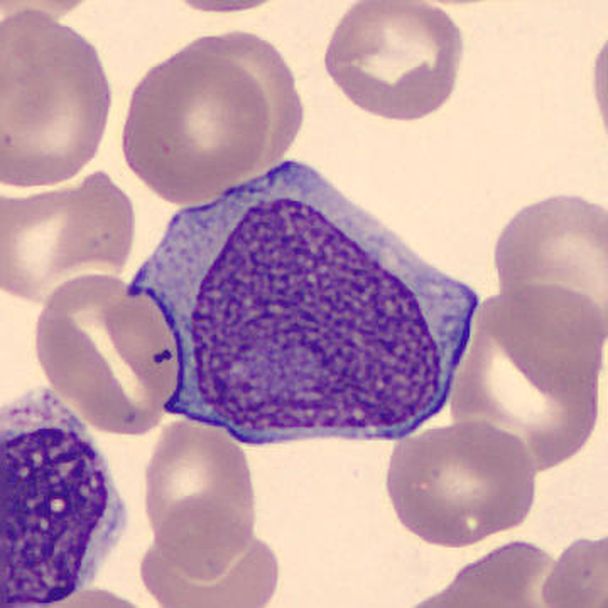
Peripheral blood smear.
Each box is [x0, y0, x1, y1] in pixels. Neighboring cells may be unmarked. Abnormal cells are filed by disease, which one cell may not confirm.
Myeloblast: [128, 158, 474, 448]